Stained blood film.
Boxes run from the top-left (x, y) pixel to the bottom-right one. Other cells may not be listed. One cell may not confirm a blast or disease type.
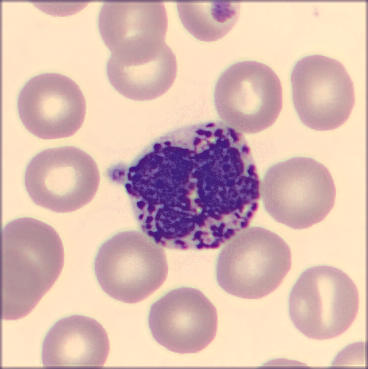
(123, 119) to (262, 253): basophil